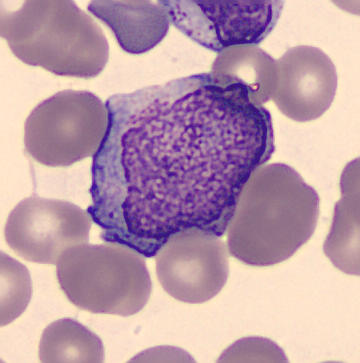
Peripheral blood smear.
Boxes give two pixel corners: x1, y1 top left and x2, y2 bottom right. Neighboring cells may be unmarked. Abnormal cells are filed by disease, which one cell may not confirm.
Myeloblast: x1=86 y1=71 x2=271 y2=257